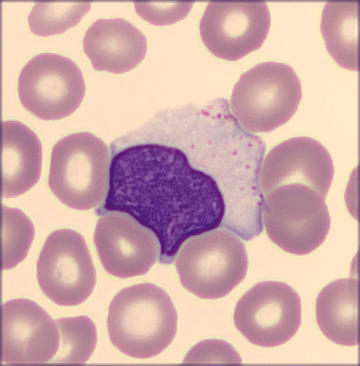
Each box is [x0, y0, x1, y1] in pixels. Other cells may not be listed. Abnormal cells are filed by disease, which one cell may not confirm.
Microscope photo of a blood film.
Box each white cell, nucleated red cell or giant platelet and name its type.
Large granular lymphocyte: [99, 99, 266, 265]